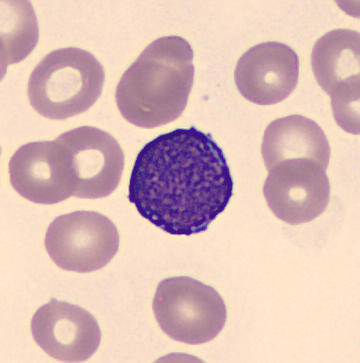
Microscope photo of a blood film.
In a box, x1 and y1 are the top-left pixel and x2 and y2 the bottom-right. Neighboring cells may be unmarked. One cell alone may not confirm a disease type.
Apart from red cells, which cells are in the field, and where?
Lymphoblast: x1=127 y1=125 x2=234 y2=236